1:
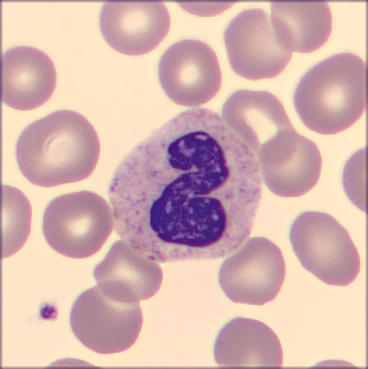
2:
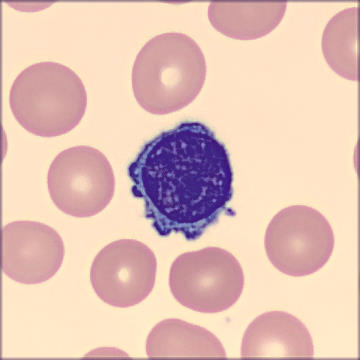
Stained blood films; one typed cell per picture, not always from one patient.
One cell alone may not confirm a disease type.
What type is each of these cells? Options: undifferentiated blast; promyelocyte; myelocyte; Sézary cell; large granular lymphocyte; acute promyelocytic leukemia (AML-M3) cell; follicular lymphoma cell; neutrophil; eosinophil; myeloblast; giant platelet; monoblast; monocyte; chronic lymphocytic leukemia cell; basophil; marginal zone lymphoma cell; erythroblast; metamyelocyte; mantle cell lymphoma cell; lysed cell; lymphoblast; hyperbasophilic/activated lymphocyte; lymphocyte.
1: neutrophil
2: chronic lymphocytic leukemia cell